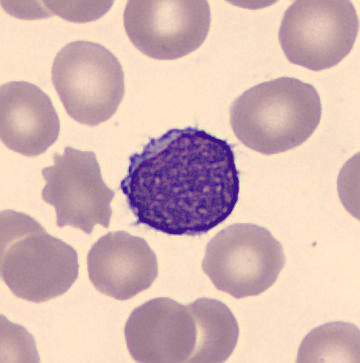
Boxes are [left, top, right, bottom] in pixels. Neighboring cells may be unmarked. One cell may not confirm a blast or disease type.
Peripheral blood smear.
Lymphocyte: [120, 125, 242, 237]